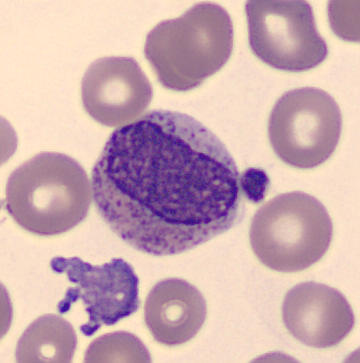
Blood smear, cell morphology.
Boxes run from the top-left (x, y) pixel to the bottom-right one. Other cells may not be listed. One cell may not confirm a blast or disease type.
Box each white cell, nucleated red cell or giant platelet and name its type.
Myelocyte: (89, 109) to (242, 257)